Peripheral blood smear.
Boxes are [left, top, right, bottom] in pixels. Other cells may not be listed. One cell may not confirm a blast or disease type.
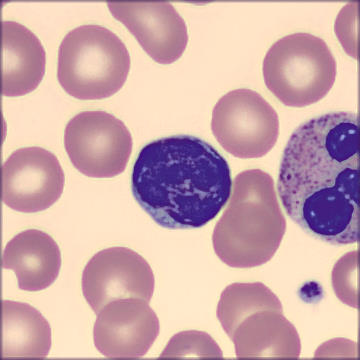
[130, 132, 232, 231]: chronic lymphocytic leukemia cell